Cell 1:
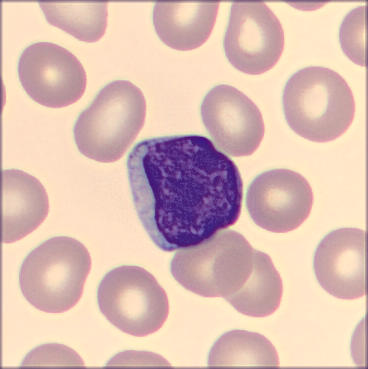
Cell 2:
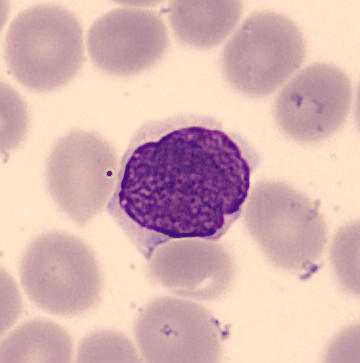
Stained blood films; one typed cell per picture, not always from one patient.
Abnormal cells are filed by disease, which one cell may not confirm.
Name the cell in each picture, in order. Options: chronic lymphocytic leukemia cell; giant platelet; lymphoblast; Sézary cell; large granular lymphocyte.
Cell 1: chronic lymphocytic leukemia cell
Cell 2: Sézary cell